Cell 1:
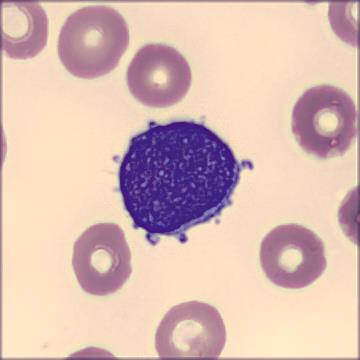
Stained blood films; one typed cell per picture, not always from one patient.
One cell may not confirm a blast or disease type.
Undifferentiated blast.
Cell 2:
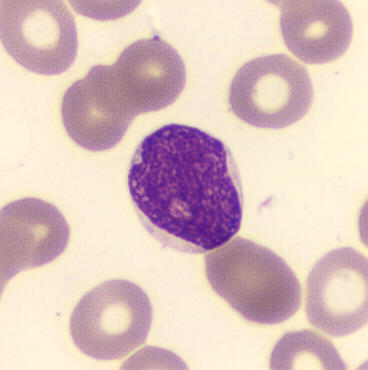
Myeloblast or undifferentiated blast (labeled differently on repeated readings).